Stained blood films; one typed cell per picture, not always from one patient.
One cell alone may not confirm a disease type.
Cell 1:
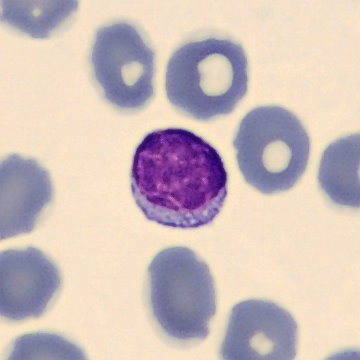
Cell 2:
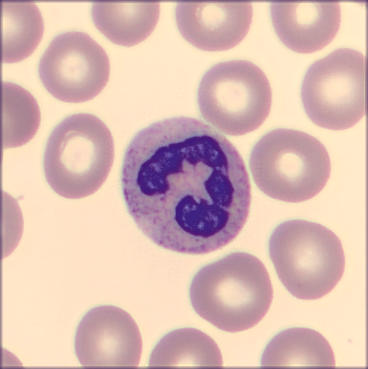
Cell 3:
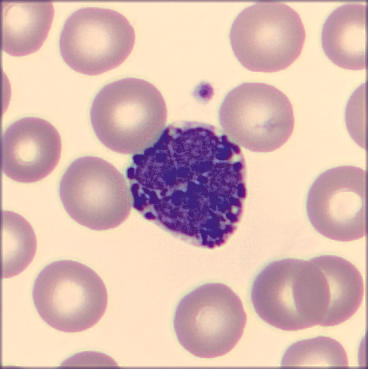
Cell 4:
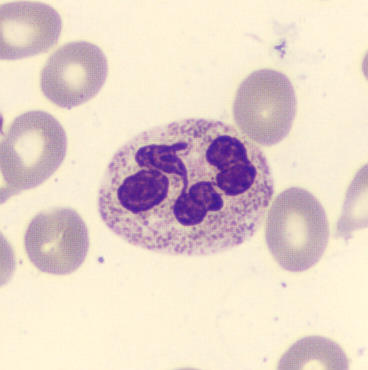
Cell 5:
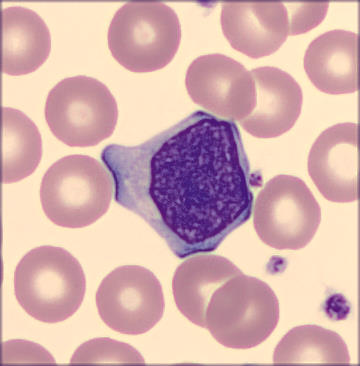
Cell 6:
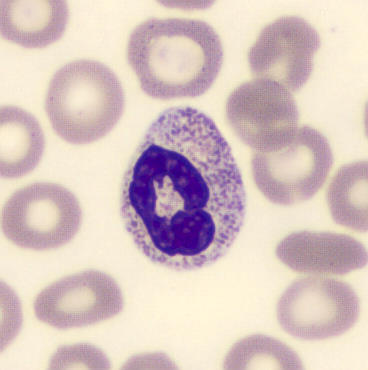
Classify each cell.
Cell 1: chronic lymphocytic leukemia cell
Cell 2: neutrophil
Cell 3: basophil
Cell 4: neutrophil
Cell 5: hyperbasophilic/activated lymphocyte
Cell 6: neutrophil